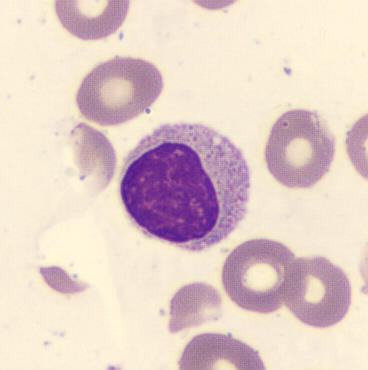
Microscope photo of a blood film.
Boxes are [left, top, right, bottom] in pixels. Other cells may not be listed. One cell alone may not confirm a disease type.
Lymphocyte: [118, 120, 254, 253]